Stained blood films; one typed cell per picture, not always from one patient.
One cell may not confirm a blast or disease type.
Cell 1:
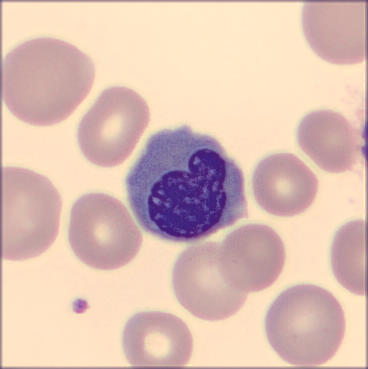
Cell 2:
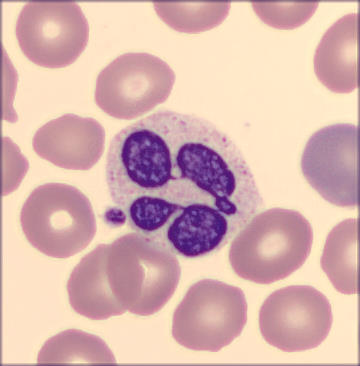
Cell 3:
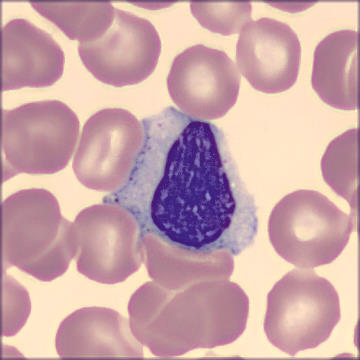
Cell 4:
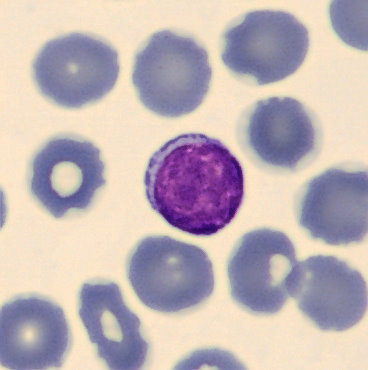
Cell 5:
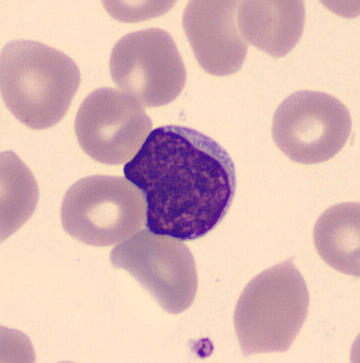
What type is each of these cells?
Cell 1: erythroblast
Cell 2: neutrophil
Cell 3: large granular lymphocyte
Cell 4: chronic lymphocytic leukemia cell
Cell 5: chronic lymphocytic leukemia cell